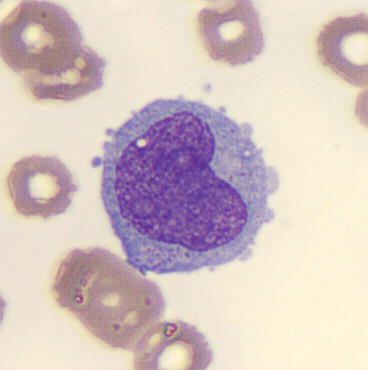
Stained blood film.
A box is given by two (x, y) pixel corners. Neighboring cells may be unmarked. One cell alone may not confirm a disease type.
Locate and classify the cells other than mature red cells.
Monoblast: (97, 93)-(281, 278)